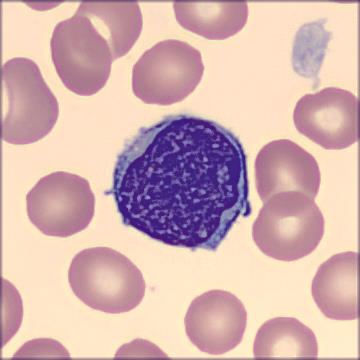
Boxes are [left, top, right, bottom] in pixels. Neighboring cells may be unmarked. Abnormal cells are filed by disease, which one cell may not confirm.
Blood smear, cell morphology.
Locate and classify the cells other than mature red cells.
Undifferentiated blast: [109, 112, 250, 253]